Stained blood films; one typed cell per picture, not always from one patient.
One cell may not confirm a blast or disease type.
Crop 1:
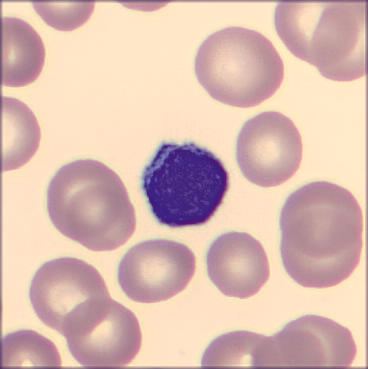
Lymphocyte.
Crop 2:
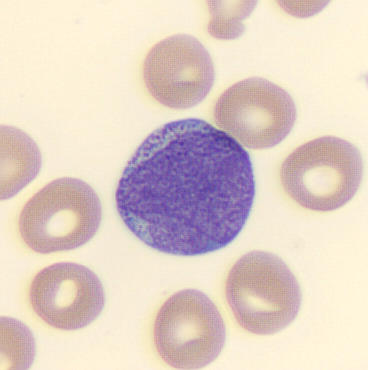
Myeloblast.
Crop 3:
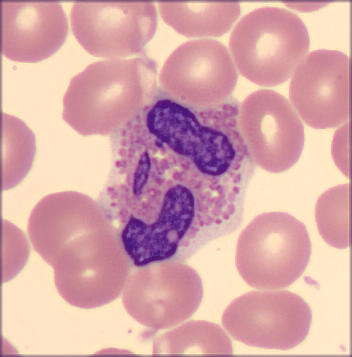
Eosinophil.